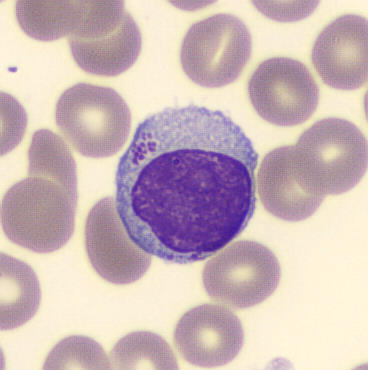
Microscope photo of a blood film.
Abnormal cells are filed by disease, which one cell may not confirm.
The cell is a large granular lymphocyte.